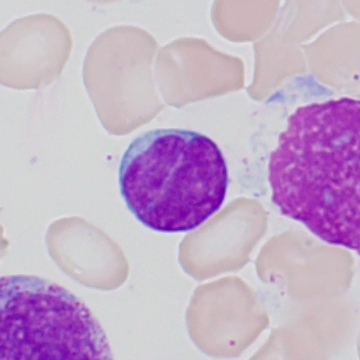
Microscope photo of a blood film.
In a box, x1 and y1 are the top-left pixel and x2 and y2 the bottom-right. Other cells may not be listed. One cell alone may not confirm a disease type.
Follicular lymphoma cell: x1=116 y1=122 x2=232 y2=236
Lysed cell: x1=252 y1=74 x2=360 y2=256